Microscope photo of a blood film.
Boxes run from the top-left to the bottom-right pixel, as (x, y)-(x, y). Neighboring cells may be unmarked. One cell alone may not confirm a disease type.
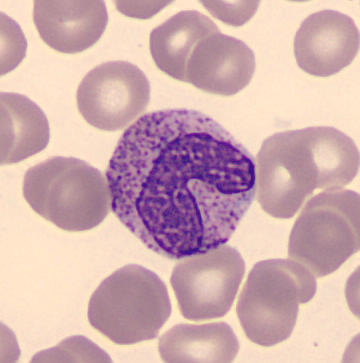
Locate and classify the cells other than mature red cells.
Metamyelocyte: (103, 107)-(256, 260)